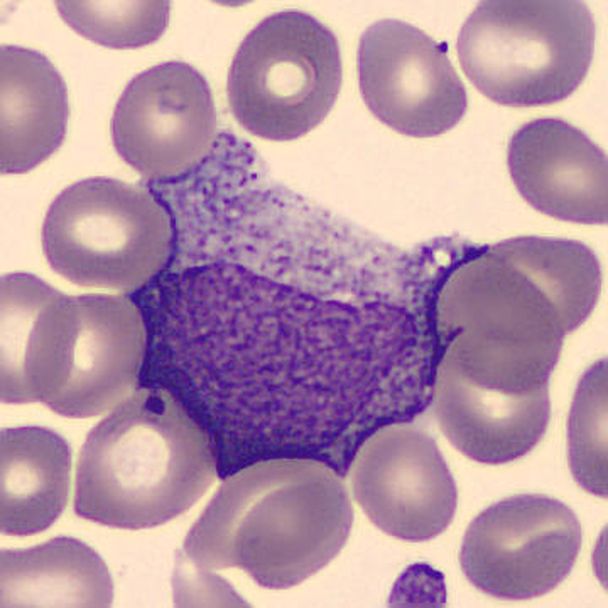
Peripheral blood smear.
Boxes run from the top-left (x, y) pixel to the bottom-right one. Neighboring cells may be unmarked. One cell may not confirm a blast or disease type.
Promyelocyte: (128, 136) to (437, 482)